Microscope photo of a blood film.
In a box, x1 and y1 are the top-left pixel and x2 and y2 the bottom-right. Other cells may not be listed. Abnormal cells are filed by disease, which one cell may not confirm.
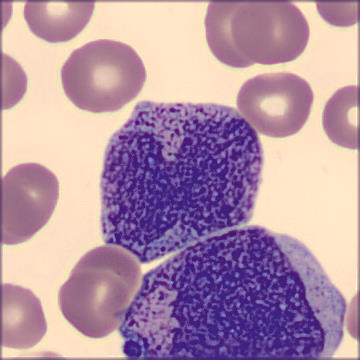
x1=97 y1=100 x2=263 y2=263: acute promyelocytic leukemia (AML-M3) cell
x1=117 y1=249 x2=351 y2=356: acute promyelocytic leukemia (AML-M3) cell